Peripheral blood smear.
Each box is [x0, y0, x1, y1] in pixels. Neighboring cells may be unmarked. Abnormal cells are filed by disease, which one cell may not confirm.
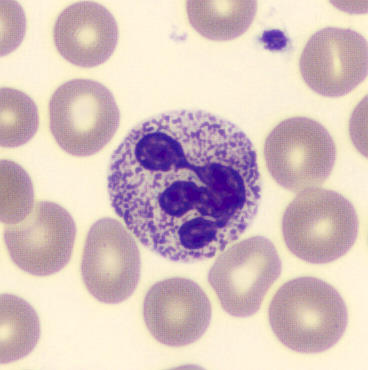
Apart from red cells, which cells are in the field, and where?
Neutrophil: [105, 104, 261, 263]